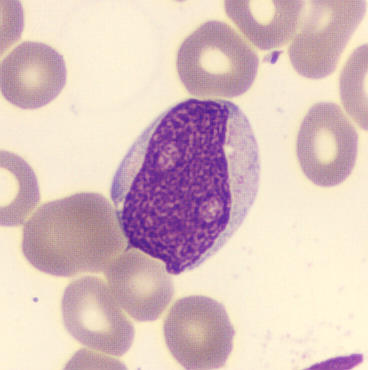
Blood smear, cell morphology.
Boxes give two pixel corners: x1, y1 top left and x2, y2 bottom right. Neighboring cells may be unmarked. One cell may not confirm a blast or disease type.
x1=110 y1=98 x2=261 y2=275: myeloblast